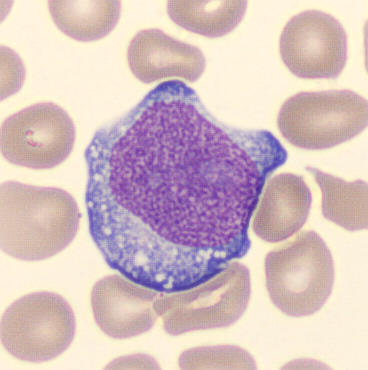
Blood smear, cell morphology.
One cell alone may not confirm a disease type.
The cell is a monoblast.